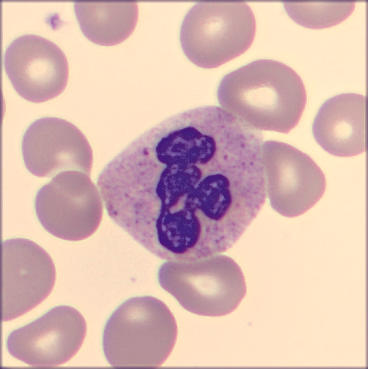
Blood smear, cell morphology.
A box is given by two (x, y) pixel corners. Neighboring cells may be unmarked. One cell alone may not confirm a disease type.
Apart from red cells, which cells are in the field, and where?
Neutrophil: (97, 102)-(267, 264)